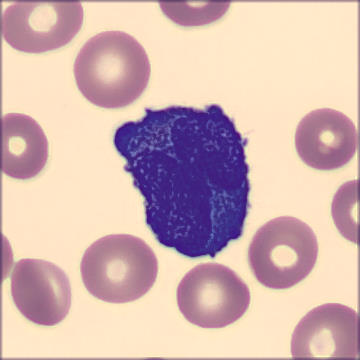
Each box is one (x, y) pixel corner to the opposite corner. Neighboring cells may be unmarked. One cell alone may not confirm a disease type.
Microscope photo of a blood film.
Acute promyelocytic leukemia (AML-M3) cell: (115, 102) to (253, 260)